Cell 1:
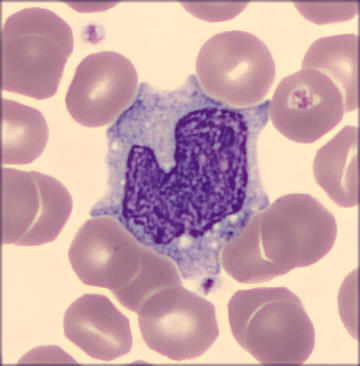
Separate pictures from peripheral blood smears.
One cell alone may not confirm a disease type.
Monocyte.
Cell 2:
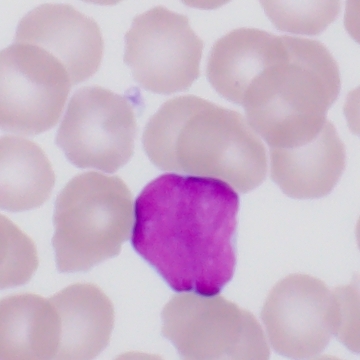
Follicular lymphoma cell.
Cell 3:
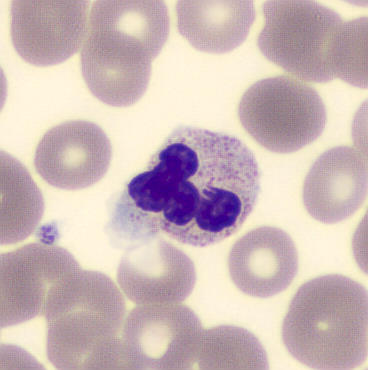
Neutrophil.
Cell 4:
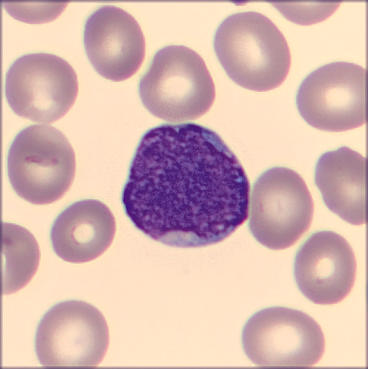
Lymphoblast.